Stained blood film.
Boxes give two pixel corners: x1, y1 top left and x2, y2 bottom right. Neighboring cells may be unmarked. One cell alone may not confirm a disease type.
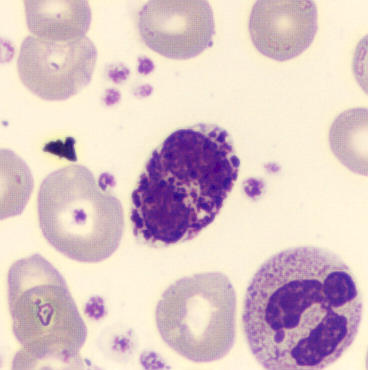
Basophil: x1=129 y1=121 x2=241 y2=249
Neutrophil: x1=229 y1=225 x2=355 y2=370